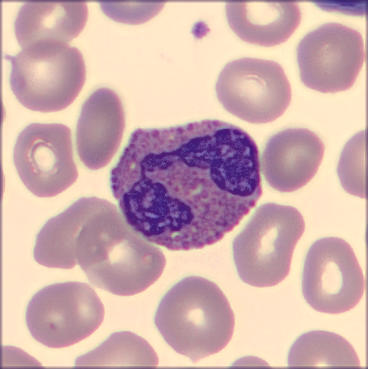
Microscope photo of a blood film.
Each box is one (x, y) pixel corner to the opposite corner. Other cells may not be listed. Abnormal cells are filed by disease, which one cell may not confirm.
Eosinophil: (109, 116) to (263, 251)
Eosinophil: (290, 0) to (367, 17)